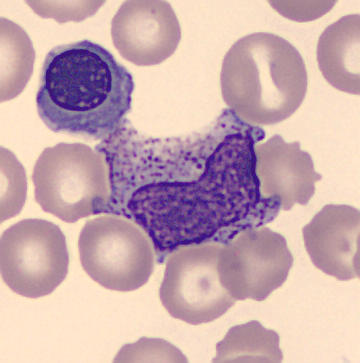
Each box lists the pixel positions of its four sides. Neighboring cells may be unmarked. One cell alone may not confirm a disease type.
Peripheral blood smear.
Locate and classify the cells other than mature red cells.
Erythroblast: left=23, top=28, right=151, bottom=127
Metamyelocyte: left=114, top=109, right=273, bottom=255